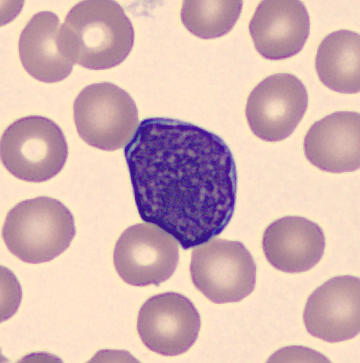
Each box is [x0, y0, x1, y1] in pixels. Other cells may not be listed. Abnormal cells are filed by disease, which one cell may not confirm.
Microscope photo of a blood film.
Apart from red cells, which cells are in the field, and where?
Lymphoblast: [123, 114, 239, 251]